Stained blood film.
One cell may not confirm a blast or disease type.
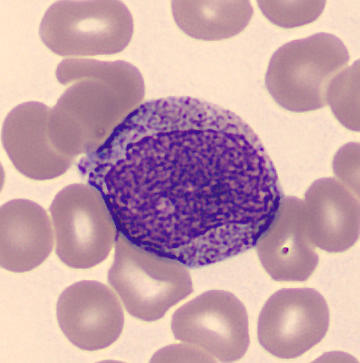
Promyelocyte.